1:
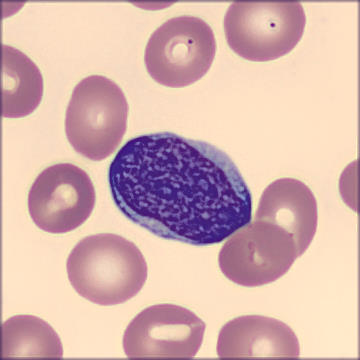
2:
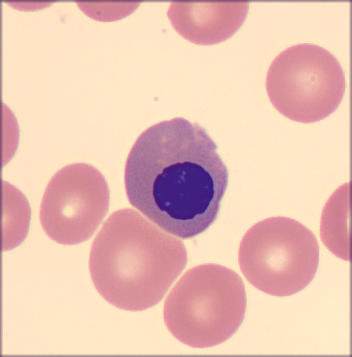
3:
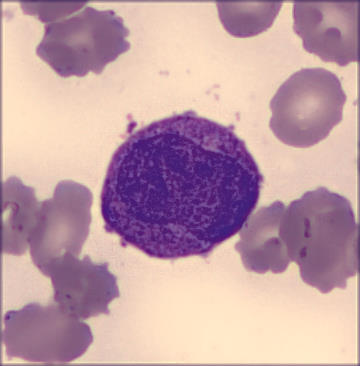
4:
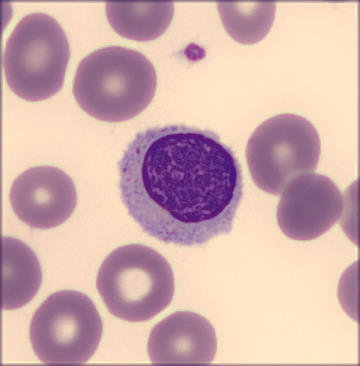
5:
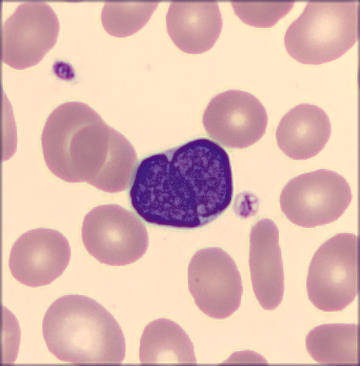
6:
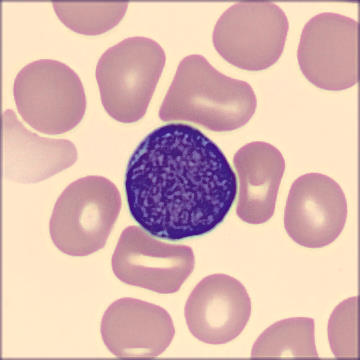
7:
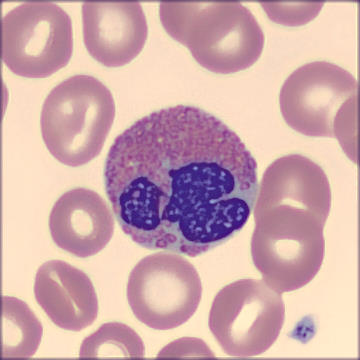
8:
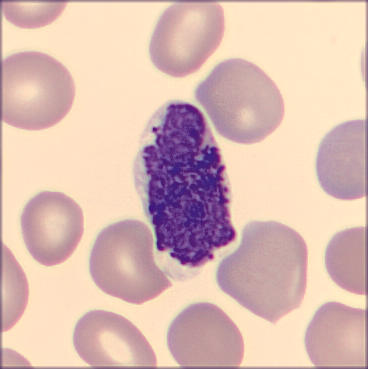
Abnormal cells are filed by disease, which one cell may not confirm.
Separate pictures from peripheral blood smears.
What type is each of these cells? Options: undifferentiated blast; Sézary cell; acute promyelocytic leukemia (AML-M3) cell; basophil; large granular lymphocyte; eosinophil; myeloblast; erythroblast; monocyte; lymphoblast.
1: undifferentiated blast
2: erythroblast
3: acute promyelocytic leukemia (AML-M3) cell
4: large granular lymphocyte
5: lymphoblast
6: undifferentiated blast
7: eosinophil
8: basophil